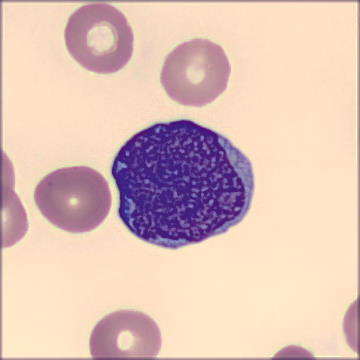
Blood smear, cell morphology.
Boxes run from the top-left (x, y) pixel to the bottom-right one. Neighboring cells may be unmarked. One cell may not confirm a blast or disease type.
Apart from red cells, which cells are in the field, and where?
Undifferentiated blast: (109, 116) to (256, 251)